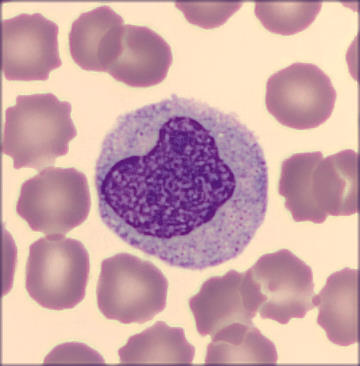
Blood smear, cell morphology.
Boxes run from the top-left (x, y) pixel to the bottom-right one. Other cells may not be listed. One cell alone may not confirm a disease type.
Monocyte: (91, 95) to (271, 272)